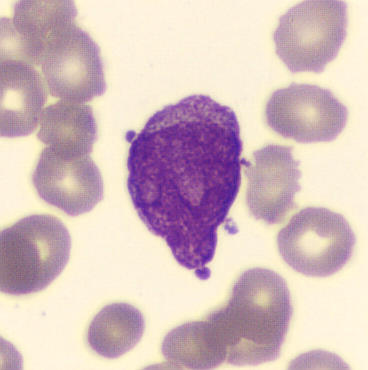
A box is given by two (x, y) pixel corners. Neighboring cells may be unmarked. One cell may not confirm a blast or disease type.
Blood smear, cell morphology.
Acute promyelocytic leukemia (AML-M3) cell: (123, 90)-(248, 275)